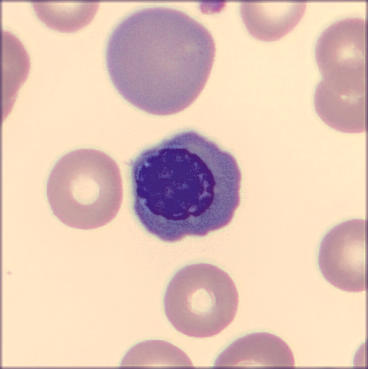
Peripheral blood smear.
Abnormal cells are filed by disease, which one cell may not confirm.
The cell is an erythroblast.